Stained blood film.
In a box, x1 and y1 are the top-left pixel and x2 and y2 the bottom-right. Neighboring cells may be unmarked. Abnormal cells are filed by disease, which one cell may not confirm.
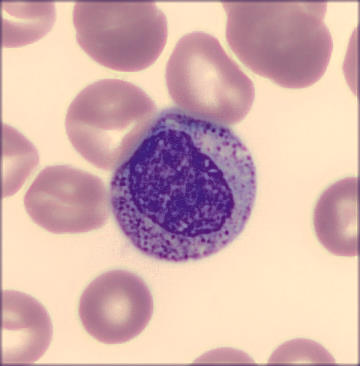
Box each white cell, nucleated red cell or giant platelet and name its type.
Myelocyte: x1=108 y1=109 x2=259 y2=264